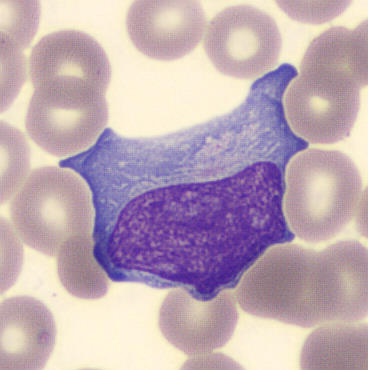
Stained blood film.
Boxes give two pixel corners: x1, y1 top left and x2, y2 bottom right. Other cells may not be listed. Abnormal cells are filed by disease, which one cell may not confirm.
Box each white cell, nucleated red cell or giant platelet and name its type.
Hyperbasophilic/activated lymphocyte: x1=65 y1=94 x2=309 y2=300